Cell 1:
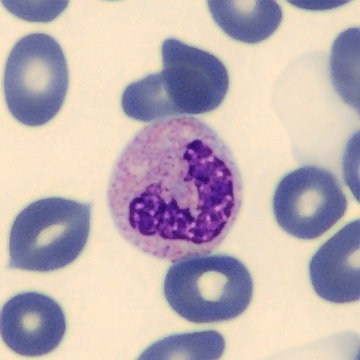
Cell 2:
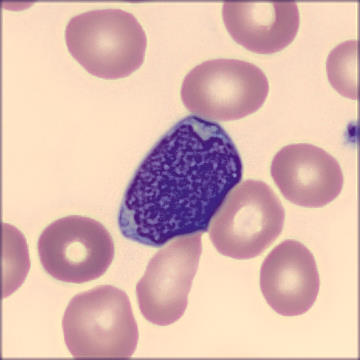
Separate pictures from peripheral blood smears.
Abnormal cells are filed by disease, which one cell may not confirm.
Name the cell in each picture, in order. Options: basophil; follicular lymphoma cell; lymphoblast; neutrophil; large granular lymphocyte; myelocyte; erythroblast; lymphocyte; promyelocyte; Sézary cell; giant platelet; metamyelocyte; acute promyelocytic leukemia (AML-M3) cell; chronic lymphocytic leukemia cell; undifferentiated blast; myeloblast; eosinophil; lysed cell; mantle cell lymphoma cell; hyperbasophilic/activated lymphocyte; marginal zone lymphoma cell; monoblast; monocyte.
Cell 1: neutrophil
Cell 2: undifferentiated blast